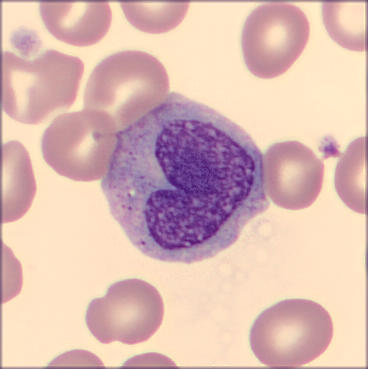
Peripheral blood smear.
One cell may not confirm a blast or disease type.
Cell type: monocyte.